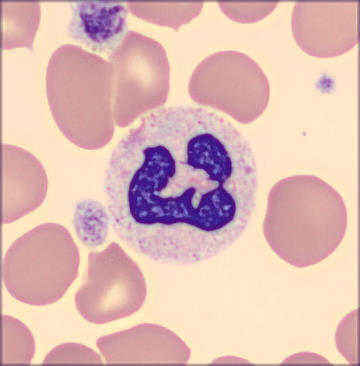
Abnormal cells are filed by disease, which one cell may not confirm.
Peripheral blood smear.
Neutrophil.